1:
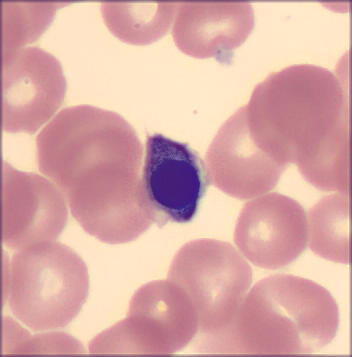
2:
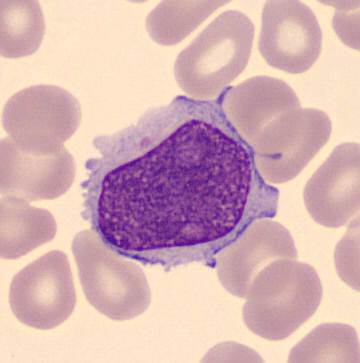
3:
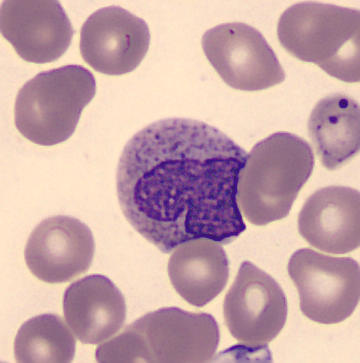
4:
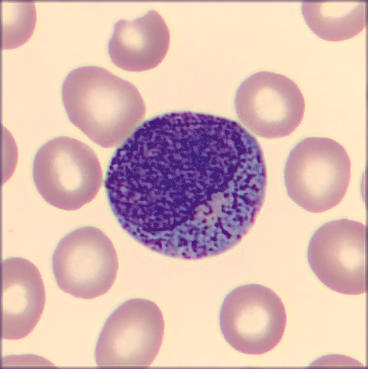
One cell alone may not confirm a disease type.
Cells from blood smears; they may come from different patients.
1: erythroblast
2: marginal zone lymphoma cell
3: metamyelocyte
4: myelocyte